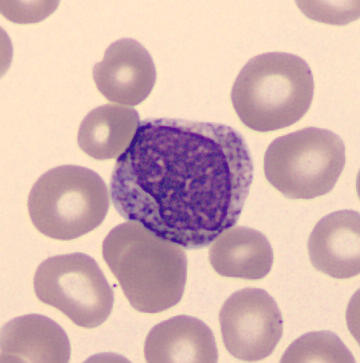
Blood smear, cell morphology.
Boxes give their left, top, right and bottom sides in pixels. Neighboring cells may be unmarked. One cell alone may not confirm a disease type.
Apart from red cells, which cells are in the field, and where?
Myelocyte: left=109, top=115, right=254, bottom=249